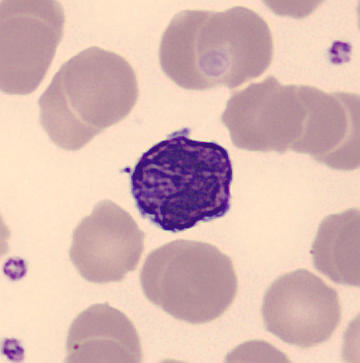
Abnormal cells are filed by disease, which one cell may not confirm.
Blood smear, cell morphology.
Sézary cell.